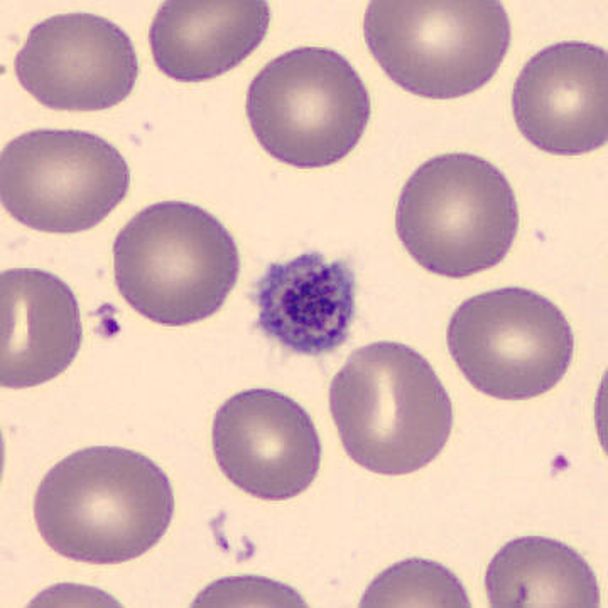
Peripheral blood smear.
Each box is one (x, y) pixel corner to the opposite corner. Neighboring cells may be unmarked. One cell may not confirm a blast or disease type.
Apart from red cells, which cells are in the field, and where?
Giant platelet: (249, 250) to (360, 353)